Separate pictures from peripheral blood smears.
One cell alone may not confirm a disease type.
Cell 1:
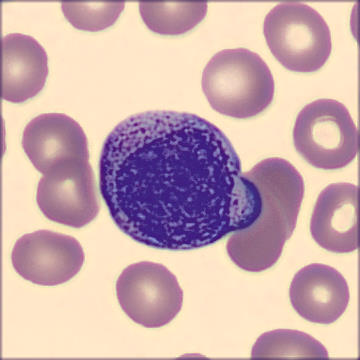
Acute promyelocytic leukemia (AML-M3) cell.
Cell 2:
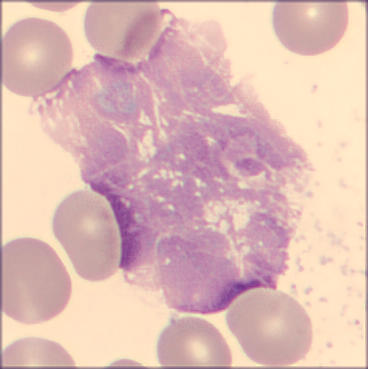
Lysed cell.